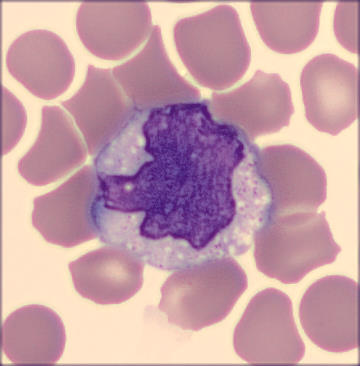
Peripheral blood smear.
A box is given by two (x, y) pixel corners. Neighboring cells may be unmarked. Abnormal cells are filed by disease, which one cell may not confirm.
(89, 99)-(264, 274): monocyte